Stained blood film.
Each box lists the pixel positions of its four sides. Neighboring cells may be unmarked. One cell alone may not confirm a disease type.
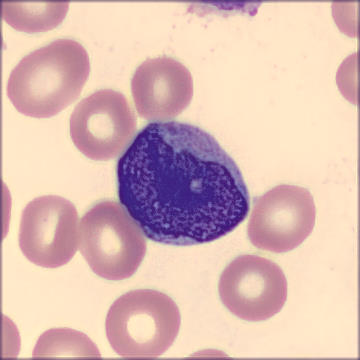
Acute promyelocytic leukemia (AML-M3) cell: left=114, top=119, right=252, bottom=249